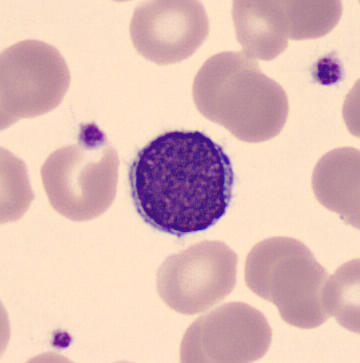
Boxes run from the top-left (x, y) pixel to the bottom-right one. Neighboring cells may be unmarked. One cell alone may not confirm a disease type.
Stained blood film.
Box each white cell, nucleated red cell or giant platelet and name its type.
Marginal zone lymphoma cell: (126, 127) to (236, 236)